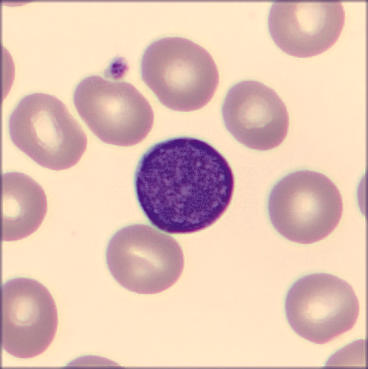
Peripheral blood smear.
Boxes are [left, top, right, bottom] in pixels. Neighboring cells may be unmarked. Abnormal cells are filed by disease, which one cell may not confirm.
Lymphoblast: [133, 134, 235, 235]